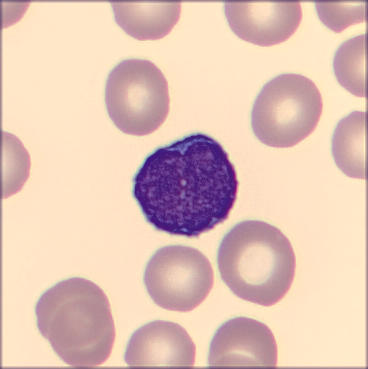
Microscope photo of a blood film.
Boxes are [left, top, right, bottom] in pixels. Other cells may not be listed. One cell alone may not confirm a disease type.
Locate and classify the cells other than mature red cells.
Chronic lymphocytic leukemia cell: [130, 129, 239, 238]